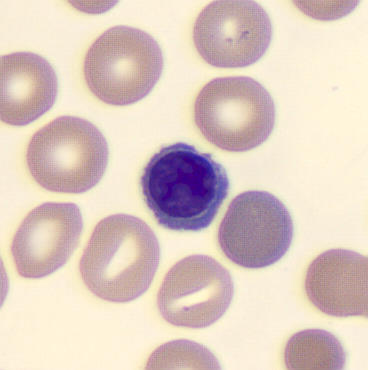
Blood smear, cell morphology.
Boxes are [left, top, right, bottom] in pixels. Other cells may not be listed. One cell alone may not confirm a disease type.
[139, 139, 232, 233]: erythroblast